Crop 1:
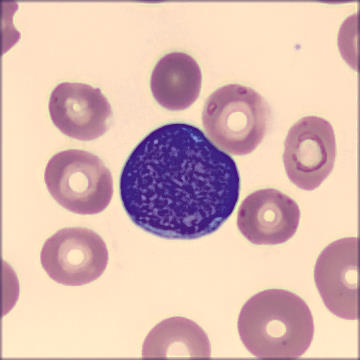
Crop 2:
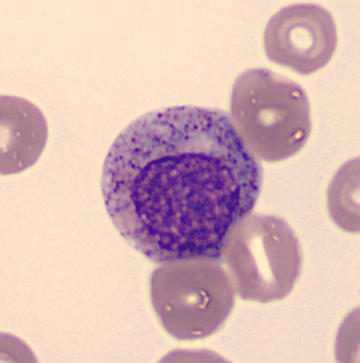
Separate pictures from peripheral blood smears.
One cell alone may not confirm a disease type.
Crop 1: lymphoblast
Crop 2: myelocyte